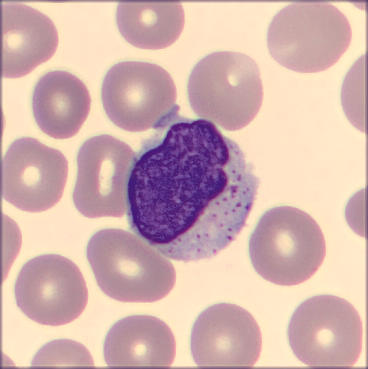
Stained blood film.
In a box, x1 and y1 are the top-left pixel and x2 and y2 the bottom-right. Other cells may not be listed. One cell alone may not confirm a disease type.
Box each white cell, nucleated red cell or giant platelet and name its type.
Large granular lymphocyte: x1=124 y1=113 x2=258 y2=264